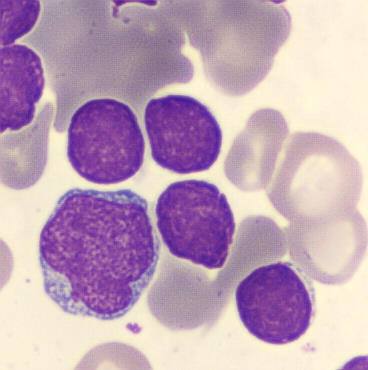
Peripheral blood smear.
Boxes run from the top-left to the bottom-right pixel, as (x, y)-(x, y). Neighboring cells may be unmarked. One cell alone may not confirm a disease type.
5 cells are marked: follicular lymphoma cell (4) and monocyte (1).
Monocyte: (30, 166)-(146, 301)
Follicular lymphoma cell: (64, 98)-(145, 183)
Follicular lymphoma cell: (144, 92)-(223, 176)
Follicular lymphoma cell: (152, 176)-(236, 270)
Follicular lymphoma cell: (235, 262)-(315, 344)